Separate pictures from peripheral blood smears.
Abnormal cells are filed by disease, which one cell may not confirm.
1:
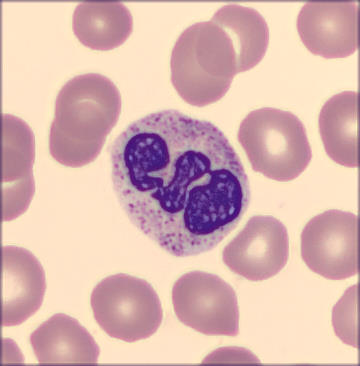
Neutrophil.
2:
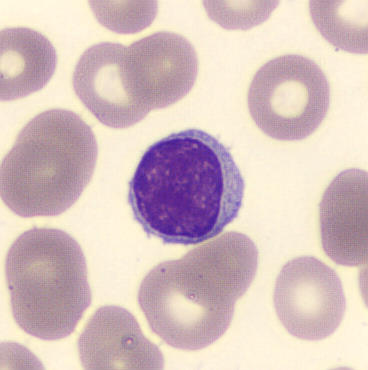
Lymphocyte.
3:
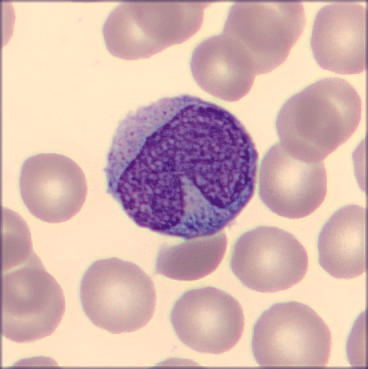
Monocyte.
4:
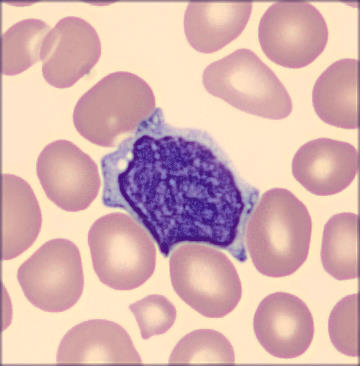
Chronic lymphocytic leukemia cell.
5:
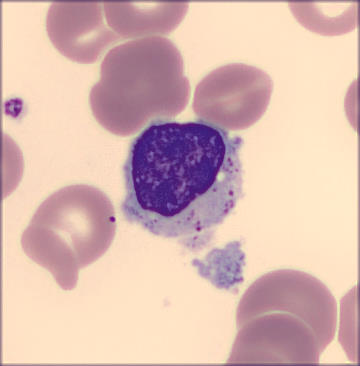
Large granular lymphocyte.
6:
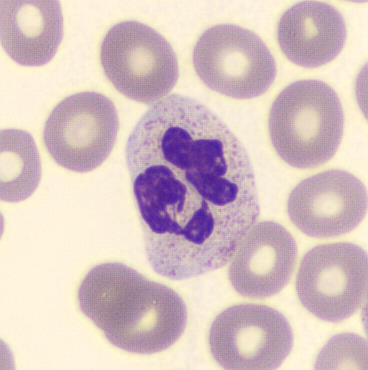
Neutrophil.